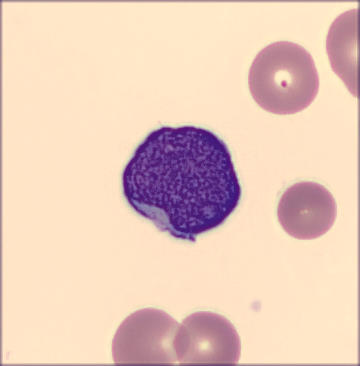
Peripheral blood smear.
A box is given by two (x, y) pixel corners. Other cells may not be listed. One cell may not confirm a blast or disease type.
(120, 123)-(242, 242): lymphoblast